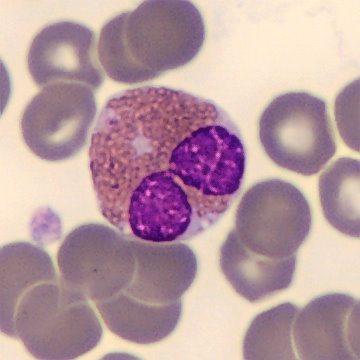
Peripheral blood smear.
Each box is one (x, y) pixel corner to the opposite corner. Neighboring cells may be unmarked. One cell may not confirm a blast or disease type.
(85, 84) to (250, 246): eosinophil